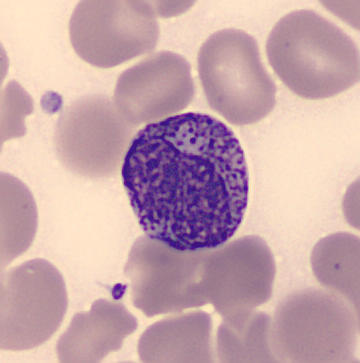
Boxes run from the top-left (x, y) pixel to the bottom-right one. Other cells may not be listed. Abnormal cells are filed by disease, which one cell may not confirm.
Stained blood film.
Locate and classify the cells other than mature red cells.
Myelocyte: (120, 110) to (252, 253)